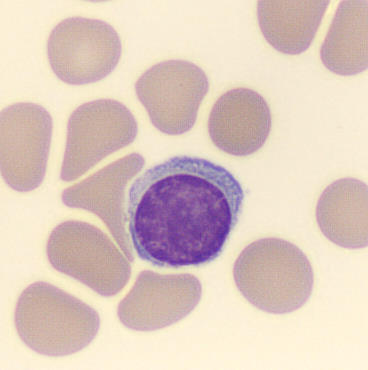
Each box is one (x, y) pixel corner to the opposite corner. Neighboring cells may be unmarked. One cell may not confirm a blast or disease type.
Microscope photo of a blood film.
Large granular lymphocyte: (125, 152) to (247, 273)